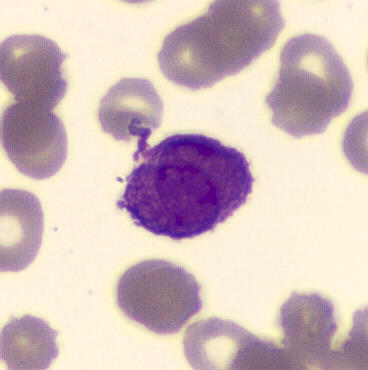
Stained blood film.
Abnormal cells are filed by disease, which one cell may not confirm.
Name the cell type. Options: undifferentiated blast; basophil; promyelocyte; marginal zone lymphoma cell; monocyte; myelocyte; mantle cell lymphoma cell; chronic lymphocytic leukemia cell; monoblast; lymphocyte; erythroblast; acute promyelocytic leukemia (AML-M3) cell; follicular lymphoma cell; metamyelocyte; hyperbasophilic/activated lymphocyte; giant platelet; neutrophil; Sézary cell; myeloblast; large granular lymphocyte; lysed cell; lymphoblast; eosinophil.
The cell is an acute promyelocytic leukemia (AML-M3) cell.